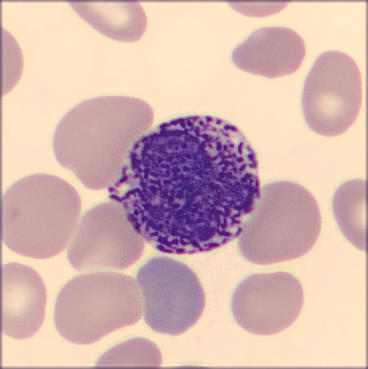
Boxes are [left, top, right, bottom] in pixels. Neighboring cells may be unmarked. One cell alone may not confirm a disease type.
Microscope photo of a blood film.
[113, 111, 260, 256]: basophil